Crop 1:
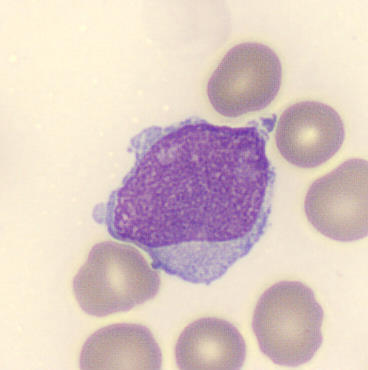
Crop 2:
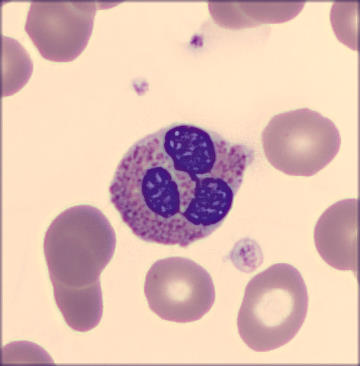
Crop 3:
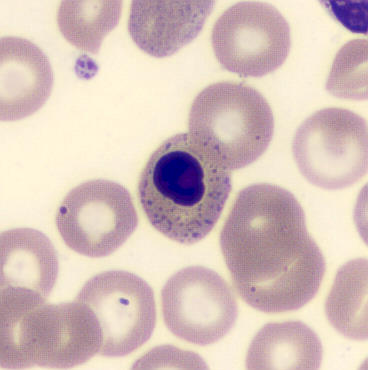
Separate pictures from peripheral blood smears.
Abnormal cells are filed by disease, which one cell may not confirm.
Crop 1: undifferentiated blast
Crop 2: eosinophil
Crop 3: erythroblast